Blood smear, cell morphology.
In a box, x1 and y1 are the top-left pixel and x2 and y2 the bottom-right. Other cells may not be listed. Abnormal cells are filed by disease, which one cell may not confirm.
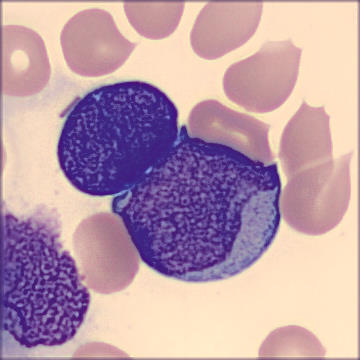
3 cells are marked: lysed cell (1), undifferentiated blast (1) and myeloblast (1).
Lysed cell: x1=0 y1=199 x2=104 y2=332
Undifferentiated blast: x1=55 y1=79 x2=179 y2=198
Myeloblast: x1=113 y1=103 x2=284 y2=287